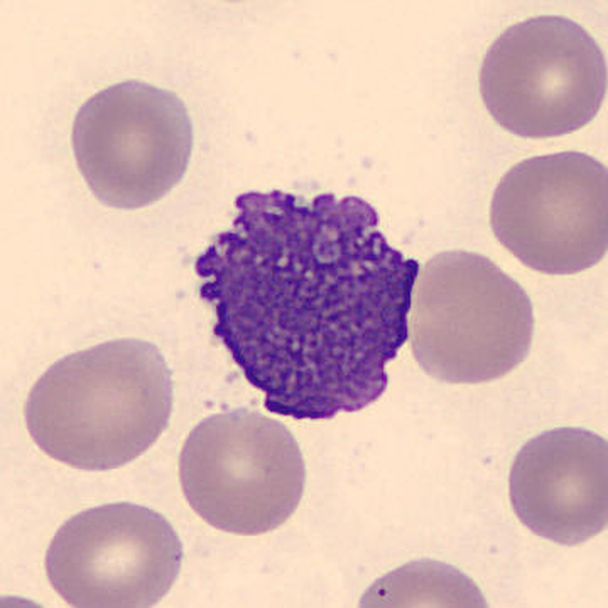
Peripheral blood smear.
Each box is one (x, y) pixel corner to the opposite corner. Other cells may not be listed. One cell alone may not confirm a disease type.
Lysed cell: (194, 180) to (422, 422)